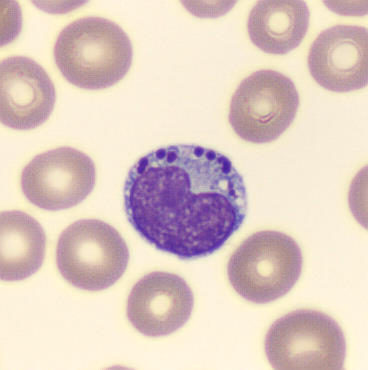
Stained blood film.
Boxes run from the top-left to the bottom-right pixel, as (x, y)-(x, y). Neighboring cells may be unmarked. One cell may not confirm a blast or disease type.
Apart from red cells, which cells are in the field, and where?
Large granular lymphocyte: (120, 137)-(250, 261)